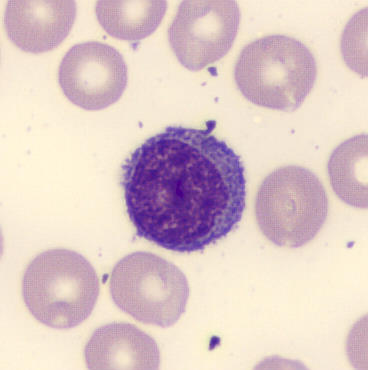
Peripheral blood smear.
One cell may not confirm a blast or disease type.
The cell is a lymphoblast.